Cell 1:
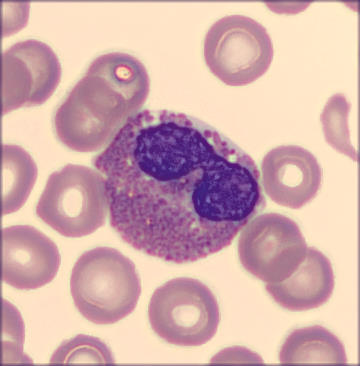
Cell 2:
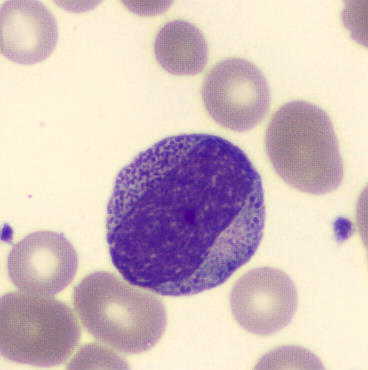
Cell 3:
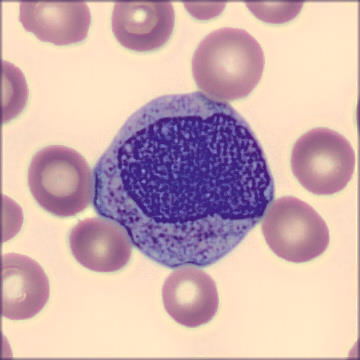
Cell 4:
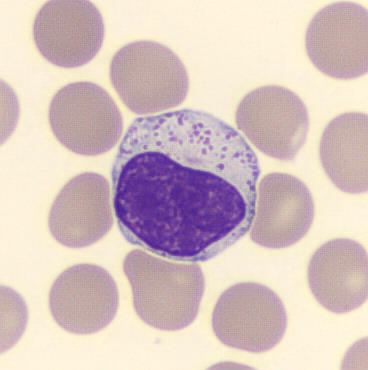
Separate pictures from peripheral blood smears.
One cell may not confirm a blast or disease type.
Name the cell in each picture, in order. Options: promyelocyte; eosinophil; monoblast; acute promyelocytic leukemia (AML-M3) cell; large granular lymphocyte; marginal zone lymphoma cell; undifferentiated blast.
Cell 1: eosinophil
Cell 2: promyelocyte
Cell 3: acute promyelocytic leukemia (AML-M3) cell
Cell 4: large granular lymphocyte